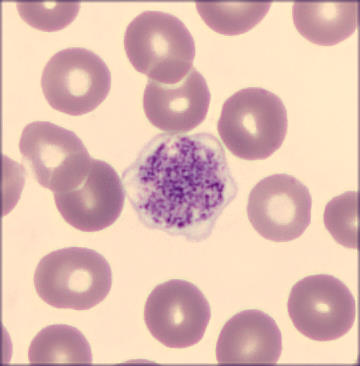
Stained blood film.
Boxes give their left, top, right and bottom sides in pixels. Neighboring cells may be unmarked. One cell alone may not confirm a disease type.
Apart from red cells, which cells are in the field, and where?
Giant platelet: left=122, top=130, right=236, bottom=242